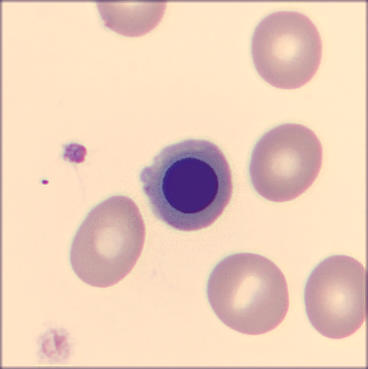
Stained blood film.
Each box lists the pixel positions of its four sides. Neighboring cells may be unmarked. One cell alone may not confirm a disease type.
Erythroblast: left=140, top=137, right=235, bottom=232